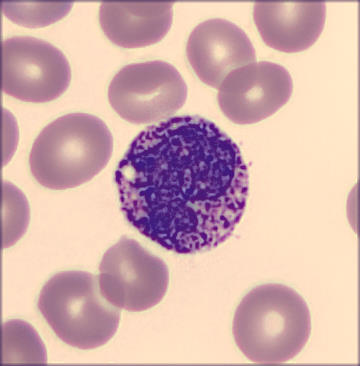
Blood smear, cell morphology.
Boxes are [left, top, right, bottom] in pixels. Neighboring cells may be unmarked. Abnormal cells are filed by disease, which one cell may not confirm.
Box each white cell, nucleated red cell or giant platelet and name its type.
Basophil: [113, 113, 251, 257]